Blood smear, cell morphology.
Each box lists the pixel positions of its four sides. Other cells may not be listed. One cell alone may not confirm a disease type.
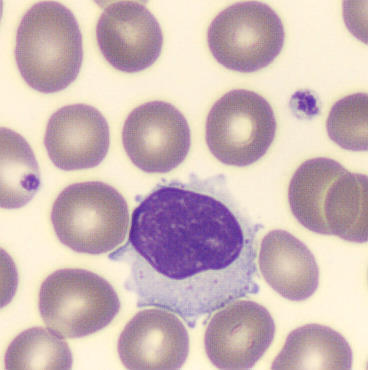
left=125, top=172, right=261, bottom=320: large granular lymphocyte